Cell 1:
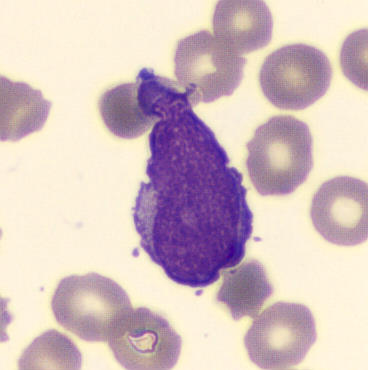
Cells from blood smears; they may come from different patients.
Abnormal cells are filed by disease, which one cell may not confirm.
Acute promyelocytic leukemia (AML-M3) cell.
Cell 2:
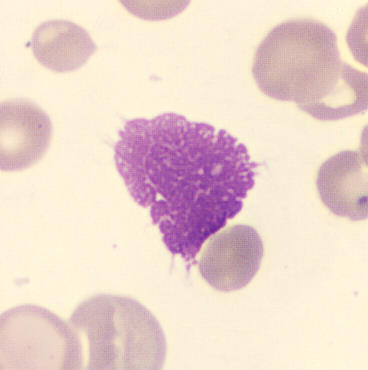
Lysed cell.
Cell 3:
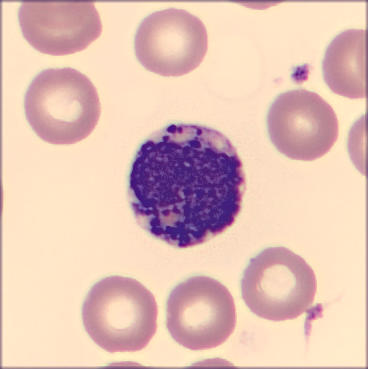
Basophil.